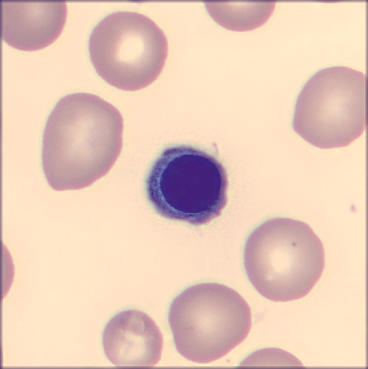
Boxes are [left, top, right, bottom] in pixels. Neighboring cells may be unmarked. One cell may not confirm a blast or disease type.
Blood smear, cell morphology.
Erythroblast: [141, 142, 230, 226]